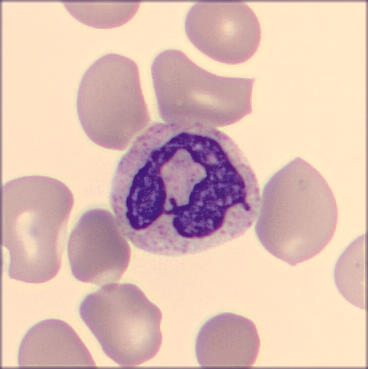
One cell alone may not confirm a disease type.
Peripheral blood smear.
Neutrophil.